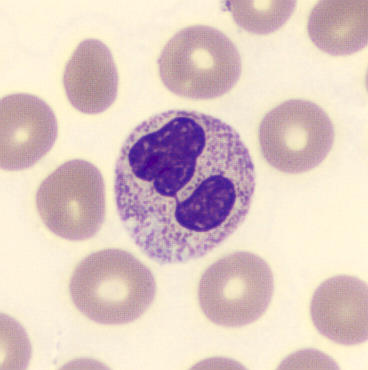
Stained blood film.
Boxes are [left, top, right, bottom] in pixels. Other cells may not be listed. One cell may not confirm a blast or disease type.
Neutrophil: [112, 107, 257, 266]